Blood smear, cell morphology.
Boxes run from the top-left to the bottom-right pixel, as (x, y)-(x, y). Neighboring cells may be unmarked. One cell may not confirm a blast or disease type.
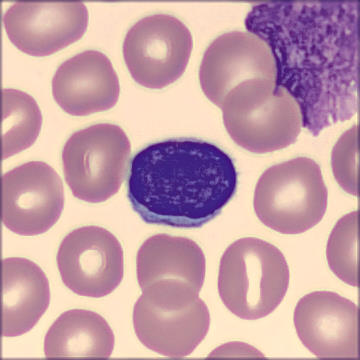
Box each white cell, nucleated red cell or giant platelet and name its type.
Chronic lymphocytic leukemia cell: (126, 133)-(239, 230)
Lysed cell: (265, 0)-(343, 135)